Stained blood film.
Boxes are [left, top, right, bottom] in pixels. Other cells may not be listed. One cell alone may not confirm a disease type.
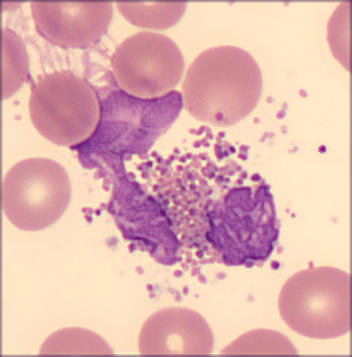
[79, 112, 279, 268]: eosinophil